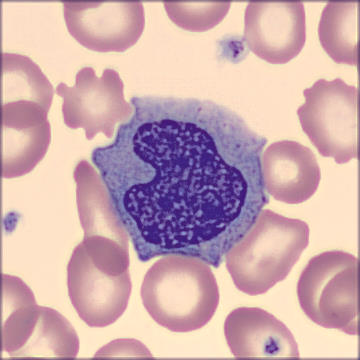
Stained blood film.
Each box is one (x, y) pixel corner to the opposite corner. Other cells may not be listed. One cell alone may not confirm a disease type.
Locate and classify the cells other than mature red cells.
Monocyte: (92, 95) to (271, 270)